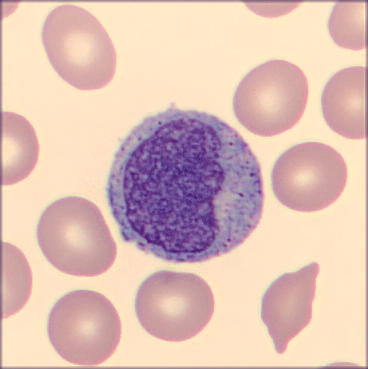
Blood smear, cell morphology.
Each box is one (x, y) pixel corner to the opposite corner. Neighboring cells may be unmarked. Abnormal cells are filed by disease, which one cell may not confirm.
Monocyte: (104, 106) to (264, 264)